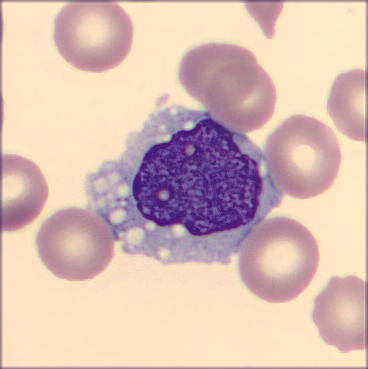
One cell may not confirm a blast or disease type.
Stained blood film.
Classified as a monocyte.